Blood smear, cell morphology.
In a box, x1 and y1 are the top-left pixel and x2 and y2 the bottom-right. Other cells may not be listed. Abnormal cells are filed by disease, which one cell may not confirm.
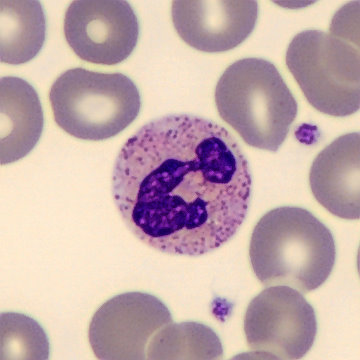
Neutrophil: x1=110 y1=112 x2=255 y2=259